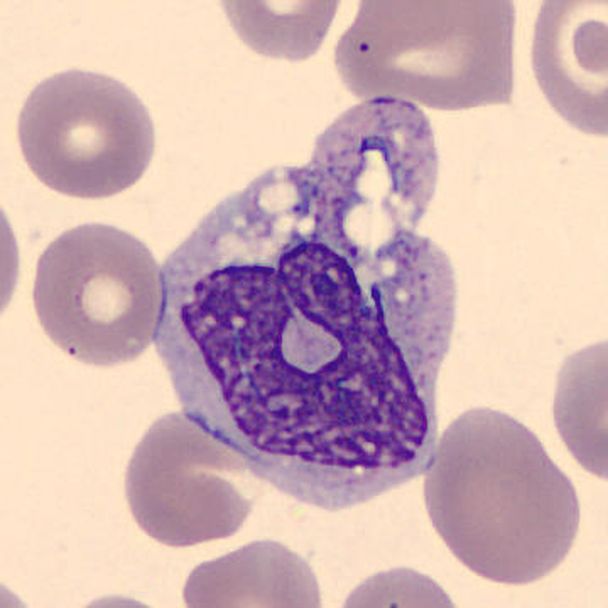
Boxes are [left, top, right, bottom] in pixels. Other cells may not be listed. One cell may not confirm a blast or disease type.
Microscope photo of a blood film.
Monocyte: [155, 100, 456, 513]